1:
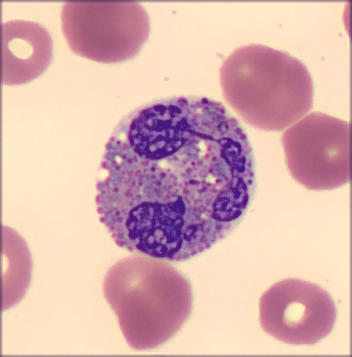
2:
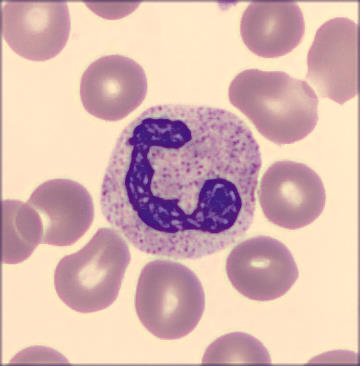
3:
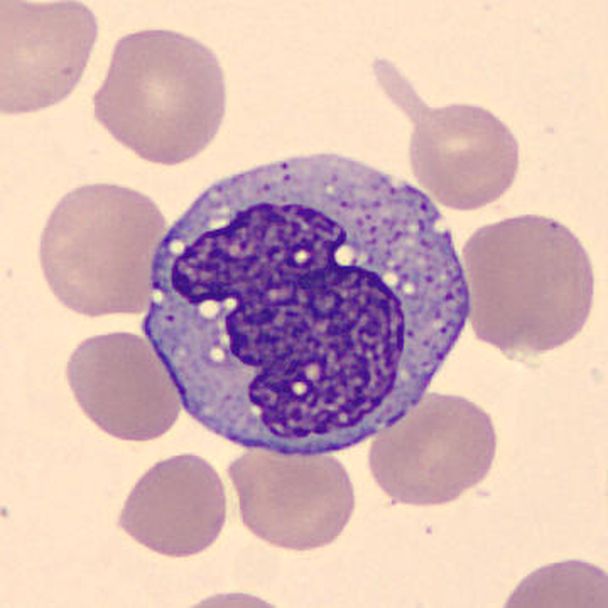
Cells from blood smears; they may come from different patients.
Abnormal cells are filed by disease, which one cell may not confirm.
1: eosinophil
2: neutrophil
3: monoblast